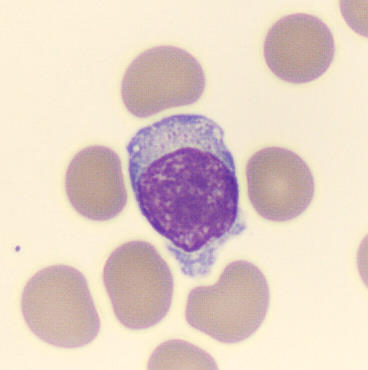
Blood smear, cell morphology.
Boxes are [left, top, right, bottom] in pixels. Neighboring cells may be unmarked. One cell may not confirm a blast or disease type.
Large granular lymphocyte: [124, 111, 245, 277]